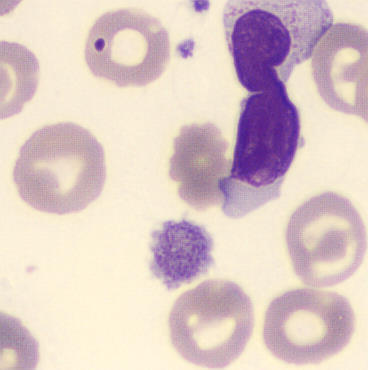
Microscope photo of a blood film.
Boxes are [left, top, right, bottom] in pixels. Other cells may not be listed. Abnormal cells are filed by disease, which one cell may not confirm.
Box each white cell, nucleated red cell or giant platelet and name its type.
Giant platelet: [118, 203, 229, 296]
Lymphocyte: [211, 0, 315, 213]